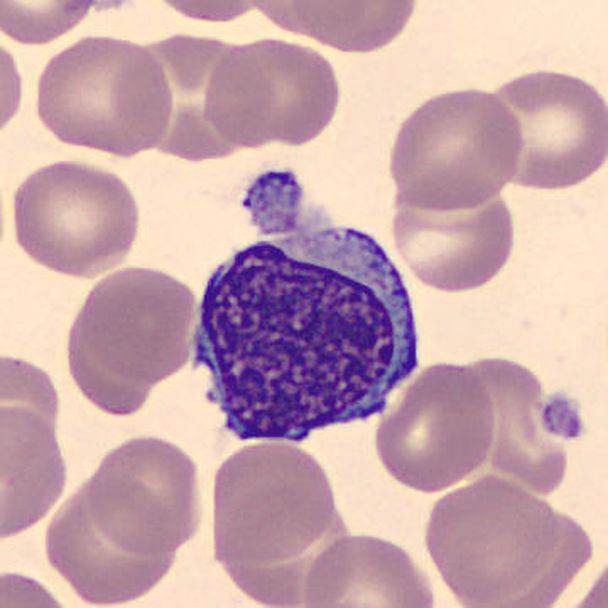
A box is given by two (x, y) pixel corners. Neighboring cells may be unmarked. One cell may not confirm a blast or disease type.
Stained blood film.
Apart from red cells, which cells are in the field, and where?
Marginal zone lymphoma cell: (195, 207)-(421, 444)